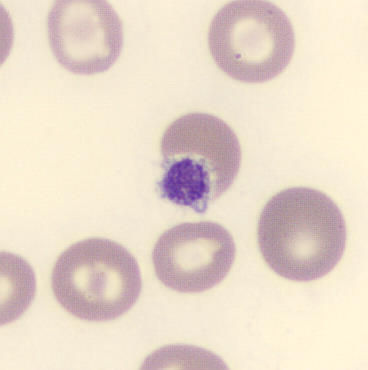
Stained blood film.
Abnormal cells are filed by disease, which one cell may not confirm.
Classified as a giant platelet.